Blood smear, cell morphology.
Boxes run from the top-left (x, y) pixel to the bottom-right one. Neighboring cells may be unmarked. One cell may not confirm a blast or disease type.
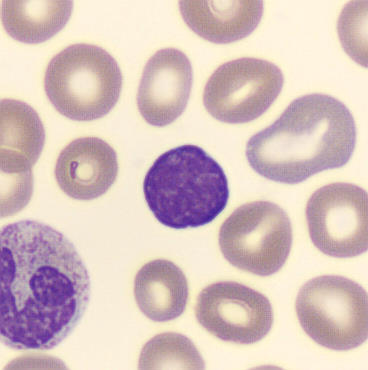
Follicular lymphoma cell: (140, 141) to (231, 234)